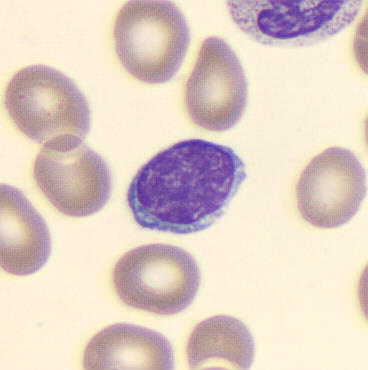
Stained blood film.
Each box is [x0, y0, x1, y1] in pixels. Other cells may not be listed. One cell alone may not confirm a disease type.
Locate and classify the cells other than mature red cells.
Chronic lymphocytic leukemia cell: [125, 135, 249, 238]
Chronic lymphocytic leukemia cell: [218, 0, 368, 51]